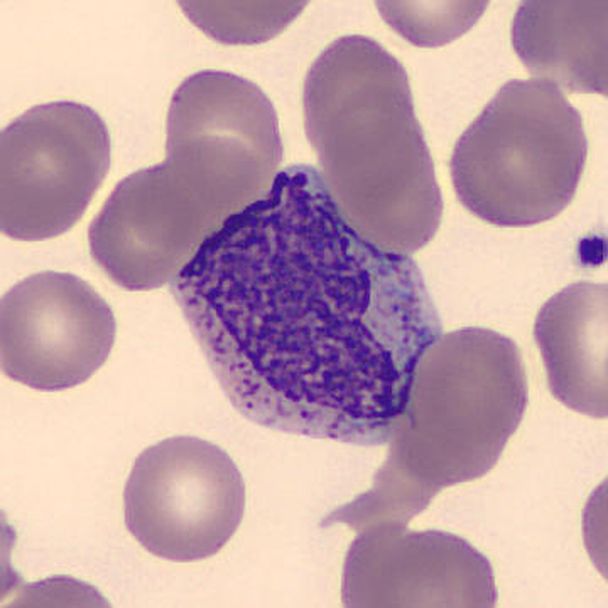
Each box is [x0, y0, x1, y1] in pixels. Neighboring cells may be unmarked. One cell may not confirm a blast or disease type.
Peripheral blood smear.
Myelocyte: [170, 167, 441, 447]